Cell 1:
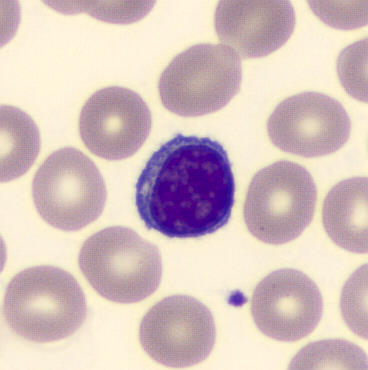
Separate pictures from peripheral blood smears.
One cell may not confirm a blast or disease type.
Lymphocyte.
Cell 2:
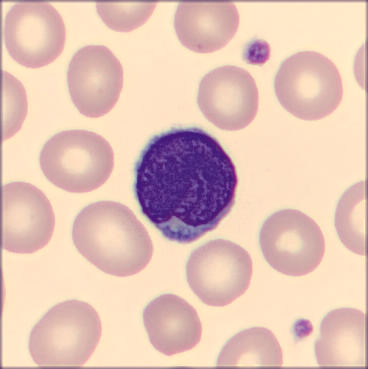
Sézary cell.
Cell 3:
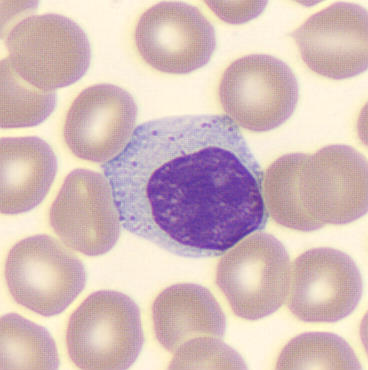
Large granular lymphocyte.
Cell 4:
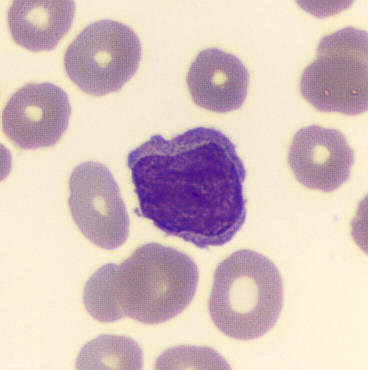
Acute promyelocytic leukemia (AML-M3) cell.
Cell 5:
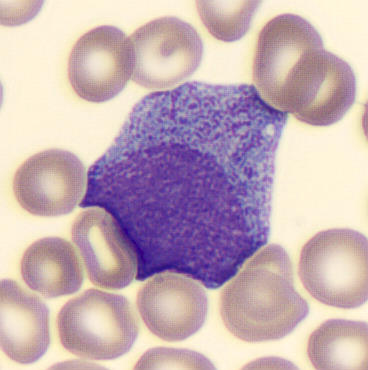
Promyelocyte.
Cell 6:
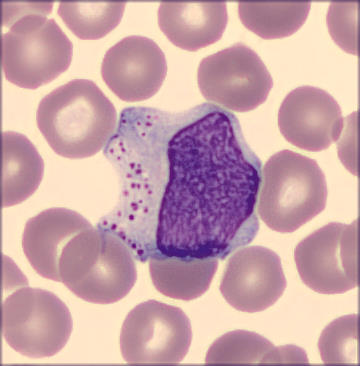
Large granular lymphocyte.
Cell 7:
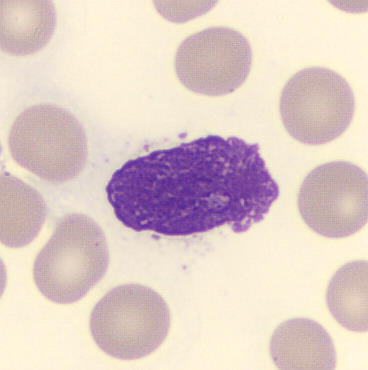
Lysed cell.
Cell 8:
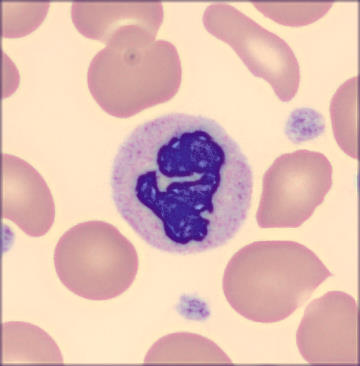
Neutrophil.